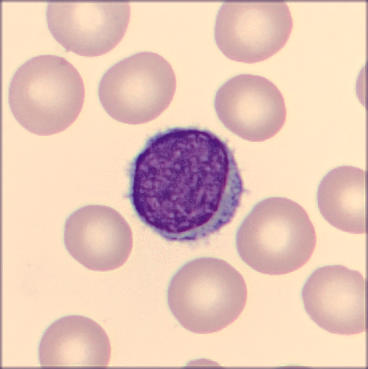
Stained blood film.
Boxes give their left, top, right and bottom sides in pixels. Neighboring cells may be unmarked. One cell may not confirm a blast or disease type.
Marginal zone lymphoma cell: left=127, top=125, right=244, bottom=243